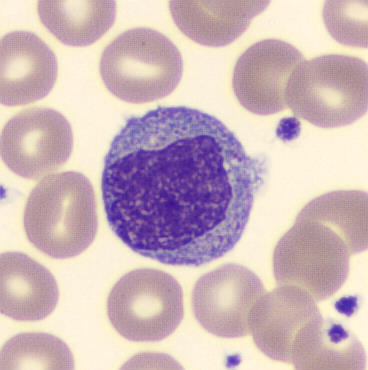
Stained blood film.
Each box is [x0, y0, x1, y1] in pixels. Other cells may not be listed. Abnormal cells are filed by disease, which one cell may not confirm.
Monocyte: [97, 102, 262, 270]